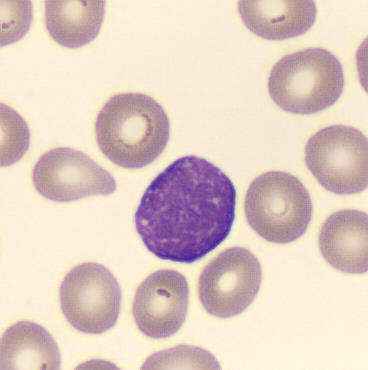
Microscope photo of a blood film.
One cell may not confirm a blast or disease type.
Cell type: lymphoblast.